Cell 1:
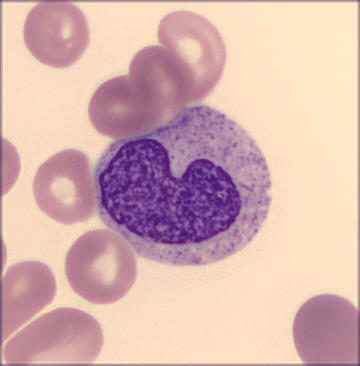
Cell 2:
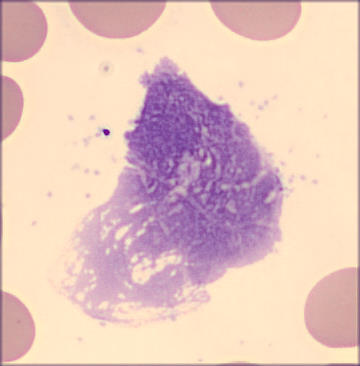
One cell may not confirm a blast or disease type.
Cells from blood smears; they may come from different patients.
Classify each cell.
Cell 1: metamyelocyte
Cell 2: lysed cell